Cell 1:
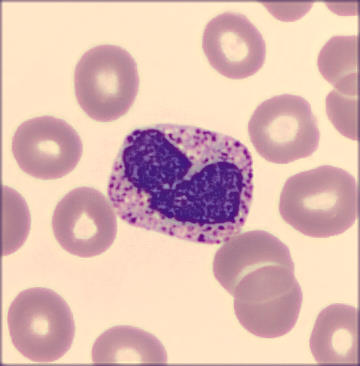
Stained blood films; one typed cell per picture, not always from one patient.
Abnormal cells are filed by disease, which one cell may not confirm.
Basophil.
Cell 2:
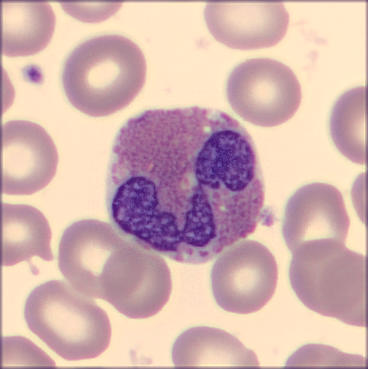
Eosinophil.